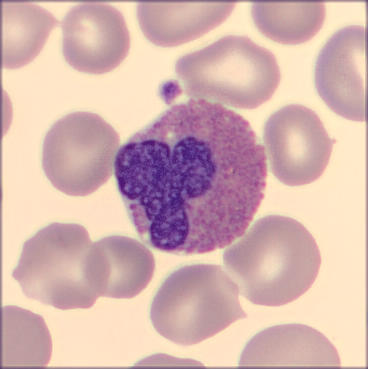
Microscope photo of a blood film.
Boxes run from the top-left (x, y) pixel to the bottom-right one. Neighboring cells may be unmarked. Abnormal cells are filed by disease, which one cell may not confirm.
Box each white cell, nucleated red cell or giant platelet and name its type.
Eosinophil: (113, 99) to (268, 256)